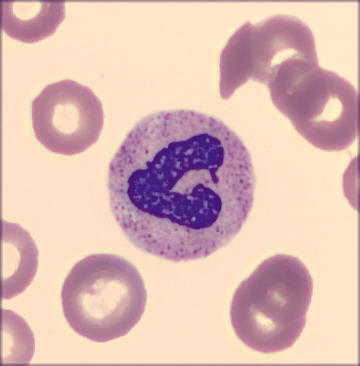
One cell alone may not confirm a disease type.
Microscope photo of a blood film.
Classified as a neutrophil.